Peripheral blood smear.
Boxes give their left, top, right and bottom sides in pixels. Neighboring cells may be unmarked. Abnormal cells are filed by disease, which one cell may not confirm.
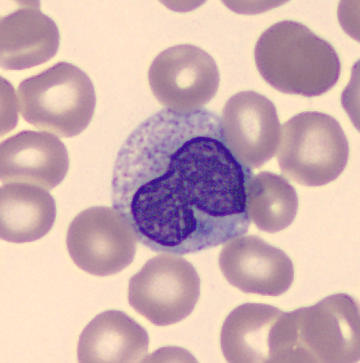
Metamyelocyte: left=108, top=103, right=255, bottom=255